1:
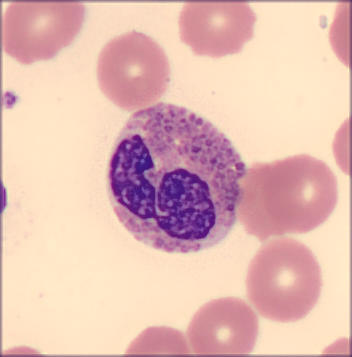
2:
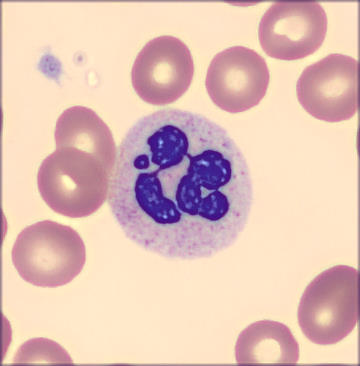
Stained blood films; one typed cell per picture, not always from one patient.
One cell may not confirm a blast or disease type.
1: eosinophil
2: neutrophil